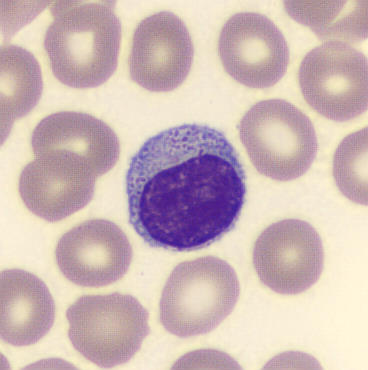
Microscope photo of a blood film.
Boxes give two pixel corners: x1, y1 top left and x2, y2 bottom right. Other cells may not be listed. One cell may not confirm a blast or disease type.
x1=116 y1=113 x2=243 y2=247: large granular lymphocyte